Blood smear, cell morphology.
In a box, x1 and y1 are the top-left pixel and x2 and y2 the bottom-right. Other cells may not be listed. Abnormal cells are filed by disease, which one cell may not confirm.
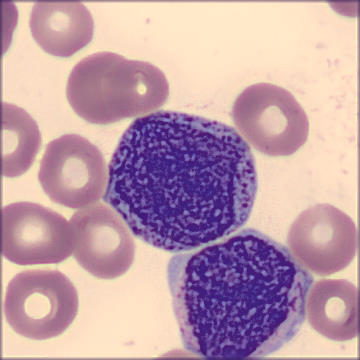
x1=103 y1=109 x2=259 y2=253: acute promyelocytic leukemia (AML-M3) cell
x1=172 y1=258 x2=309 y2=360: acute promyelocytic leukemia (AML-M3) cell